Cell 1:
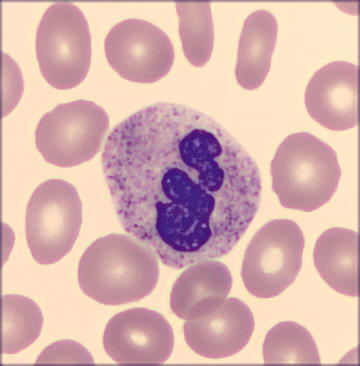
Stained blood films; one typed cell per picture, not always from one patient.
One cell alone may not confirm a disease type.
Neutrophil.
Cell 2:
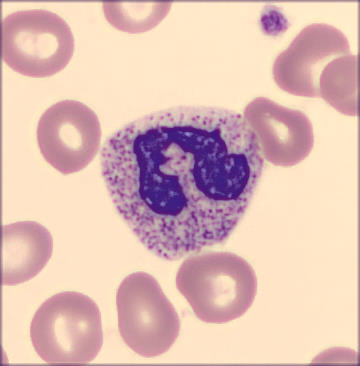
Neutrophil.
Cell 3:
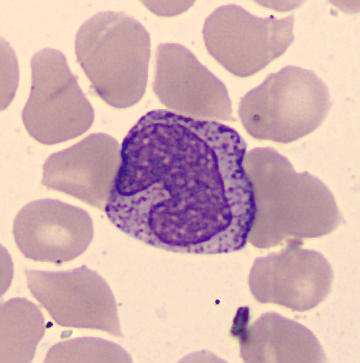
Metamyelocyte.